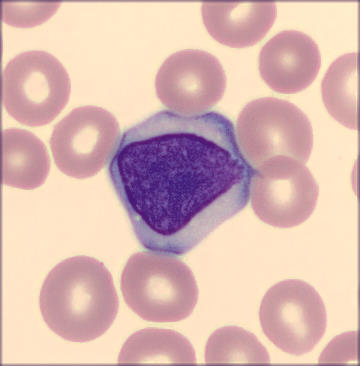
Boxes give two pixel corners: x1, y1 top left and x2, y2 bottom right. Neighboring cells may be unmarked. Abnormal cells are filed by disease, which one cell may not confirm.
Peripheral blood smear.
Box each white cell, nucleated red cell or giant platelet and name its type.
Hyperbasophilic/activated lymphocyte: x1=106 y1=104 x2=252 y2=254